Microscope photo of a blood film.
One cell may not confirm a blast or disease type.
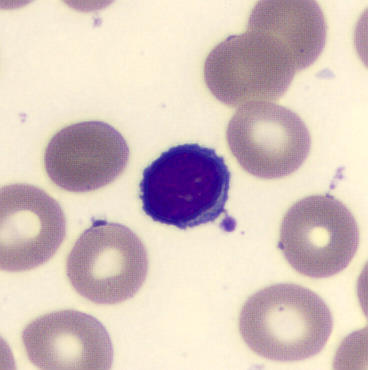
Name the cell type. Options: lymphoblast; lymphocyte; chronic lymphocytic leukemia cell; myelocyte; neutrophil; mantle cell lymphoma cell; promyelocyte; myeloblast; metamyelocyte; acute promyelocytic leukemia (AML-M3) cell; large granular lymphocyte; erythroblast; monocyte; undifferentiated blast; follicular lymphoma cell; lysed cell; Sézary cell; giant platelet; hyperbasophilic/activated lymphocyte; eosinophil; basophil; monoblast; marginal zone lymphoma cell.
Lymphocyte.